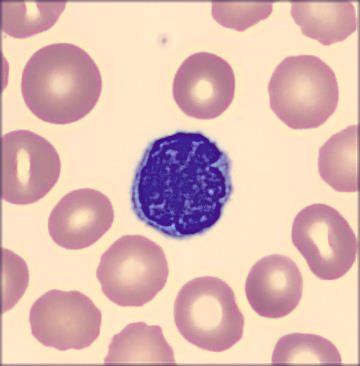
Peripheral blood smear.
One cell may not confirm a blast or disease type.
Cell type: lymphocyte.